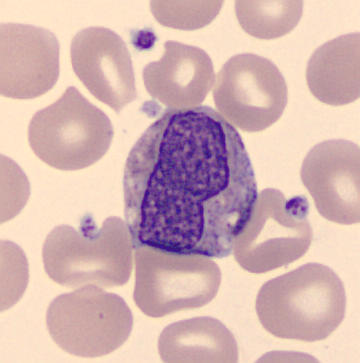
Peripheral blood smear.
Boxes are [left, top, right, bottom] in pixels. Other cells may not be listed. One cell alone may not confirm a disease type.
Metamyelocyte: [121, 104, 258, 259]